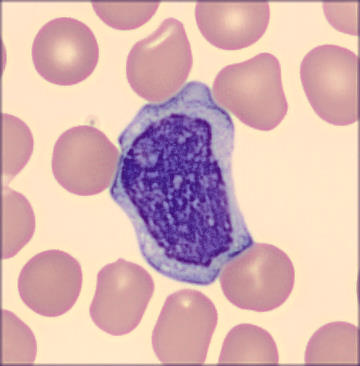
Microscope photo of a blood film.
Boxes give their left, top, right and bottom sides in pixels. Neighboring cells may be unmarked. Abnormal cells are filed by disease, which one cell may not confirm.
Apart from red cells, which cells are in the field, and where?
Marginal zone lymphoma cell: left=109, top=81, right=253, bottom=288